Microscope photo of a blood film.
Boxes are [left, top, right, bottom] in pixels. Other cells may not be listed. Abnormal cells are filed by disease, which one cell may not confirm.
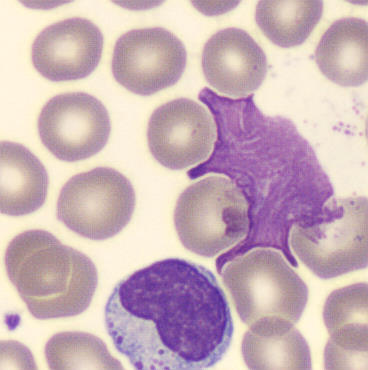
Large granular lymphocyte: [103, 252, 236, 369]
Lysed cell: [192, 71, 368, 262]